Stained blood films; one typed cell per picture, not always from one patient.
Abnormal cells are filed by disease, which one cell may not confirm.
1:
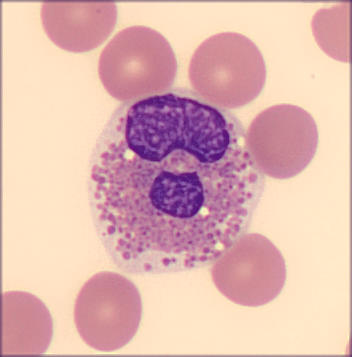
Eosinophil.
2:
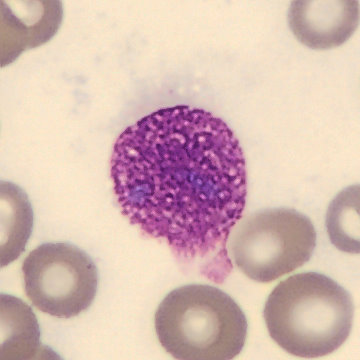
Lysed cell.
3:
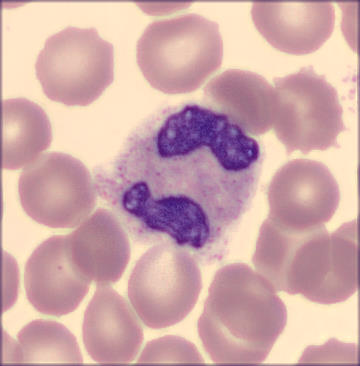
Neutrophil.
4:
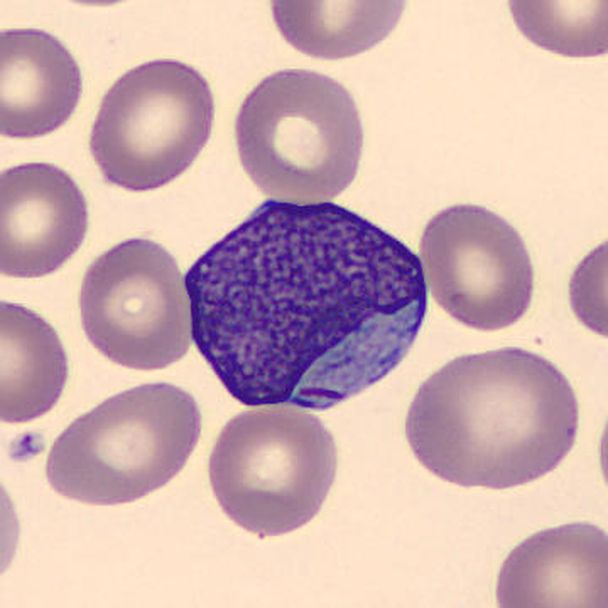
Myeloblast.
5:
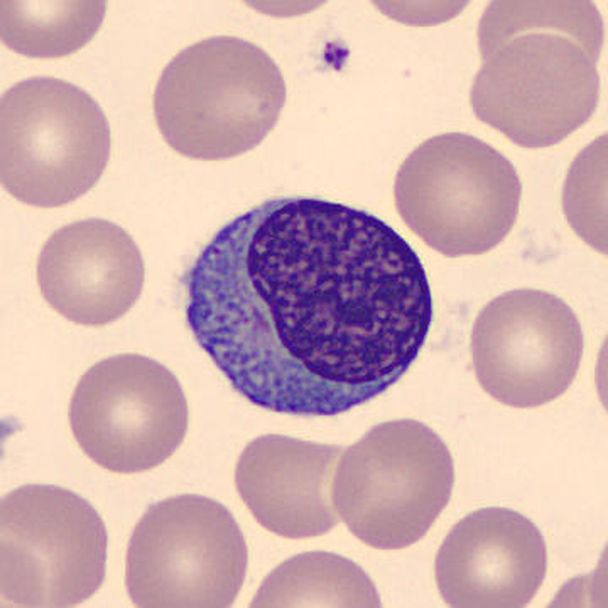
Marginal zone lymphoma cell.
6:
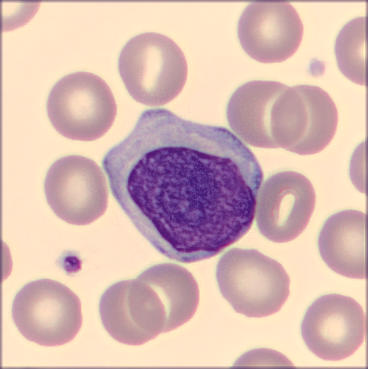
Chronic lymphocytic leukemia cell.